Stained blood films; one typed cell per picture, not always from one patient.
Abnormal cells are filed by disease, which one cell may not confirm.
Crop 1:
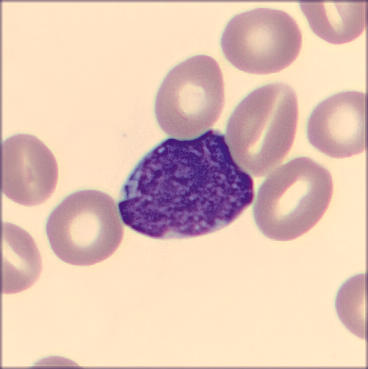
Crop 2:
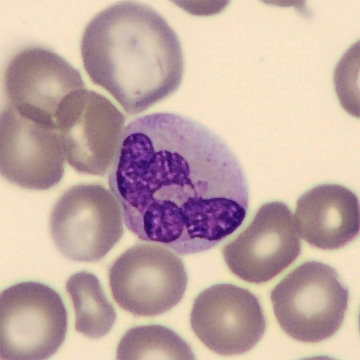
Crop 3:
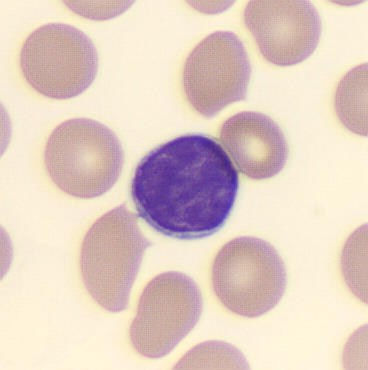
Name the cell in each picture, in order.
Crop 1: lymphoblast
Crop 2: neutrophil
Crop 3: chronic lymphocytic leukemia cell